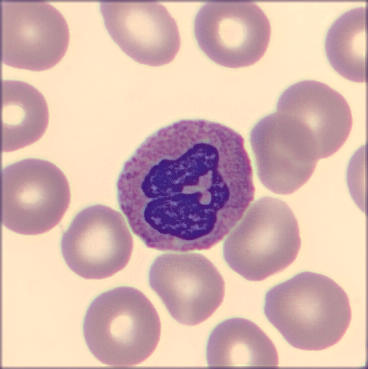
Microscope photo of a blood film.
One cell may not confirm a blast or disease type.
Cell type: eosinophil.